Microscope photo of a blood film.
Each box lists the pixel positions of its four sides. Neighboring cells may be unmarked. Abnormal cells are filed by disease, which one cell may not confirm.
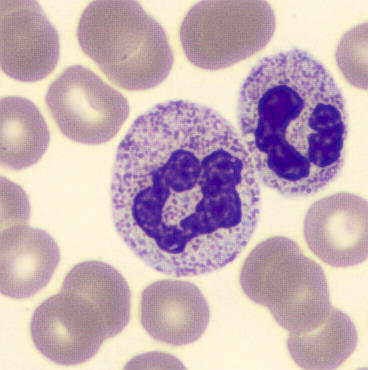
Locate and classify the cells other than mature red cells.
Neutrophil: left=107, top=98, right=264, bottom=279
Neutrophil: left=235, top=46, right=351, bottom=197